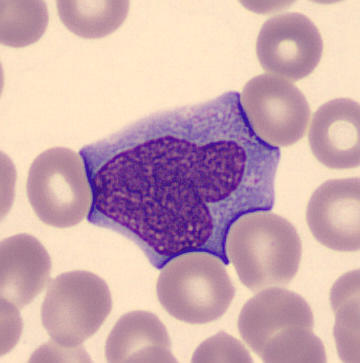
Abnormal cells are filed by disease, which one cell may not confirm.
Microscope photo of a blood film.
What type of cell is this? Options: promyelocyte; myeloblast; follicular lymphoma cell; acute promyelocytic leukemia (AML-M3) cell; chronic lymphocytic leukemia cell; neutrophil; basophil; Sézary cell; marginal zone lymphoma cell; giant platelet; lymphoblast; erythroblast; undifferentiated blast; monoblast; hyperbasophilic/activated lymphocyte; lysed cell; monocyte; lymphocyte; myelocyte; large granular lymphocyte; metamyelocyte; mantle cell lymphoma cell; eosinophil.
The cell is a hyperbasophilic/activated lymphocyte.